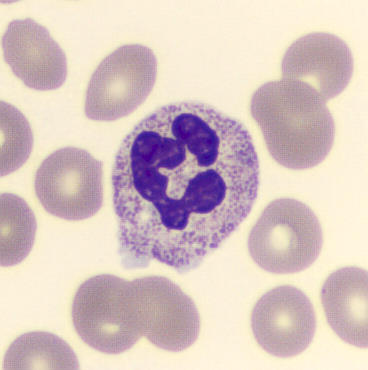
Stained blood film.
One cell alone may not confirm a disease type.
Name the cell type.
This is a neutrophil.